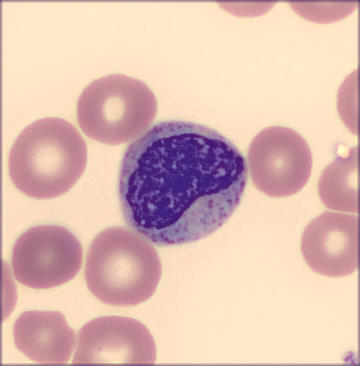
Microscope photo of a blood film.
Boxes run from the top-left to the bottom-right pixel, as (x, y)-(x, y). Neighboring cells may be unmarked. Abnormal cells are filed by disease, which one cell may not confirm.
Metamyelocyte: (116, 116)-(248, 247)